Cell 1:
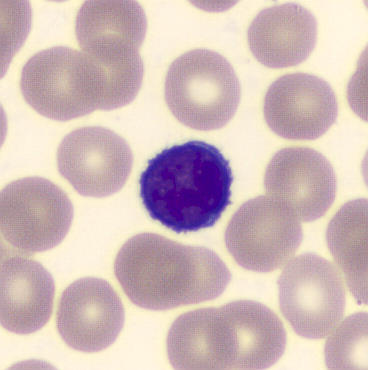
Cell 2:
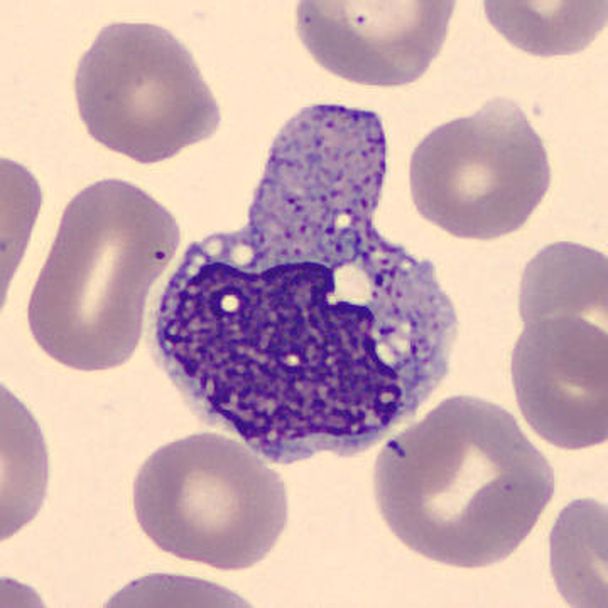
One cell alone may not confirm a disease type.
Cells from blood smears; they may come from different patients.
Cell 1: lymphocyte
Cell 2: monocyte